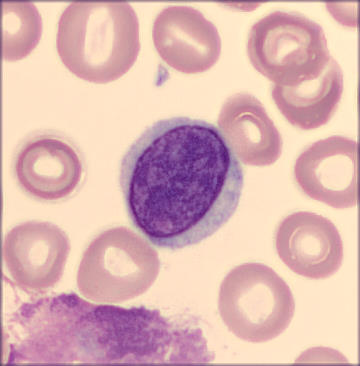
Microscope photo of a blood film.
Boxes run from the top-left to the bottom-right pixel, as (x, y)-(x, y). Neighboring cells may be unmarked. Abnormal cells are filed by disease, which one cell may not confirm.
(3, 313)-(240, 363): lysed cell
(119, 116)-(245, 251): chronic lymphocytic leukemia cell